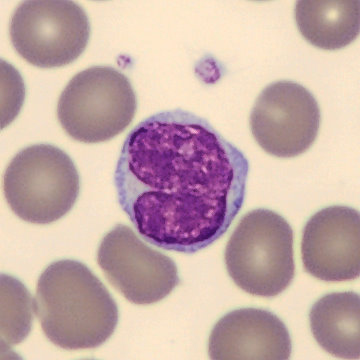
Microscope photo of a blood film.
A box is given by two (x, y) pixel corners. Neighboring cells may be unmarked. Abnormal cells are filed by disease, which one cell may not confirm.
(112, 107)-(251, 255): follicular lymphoma cell